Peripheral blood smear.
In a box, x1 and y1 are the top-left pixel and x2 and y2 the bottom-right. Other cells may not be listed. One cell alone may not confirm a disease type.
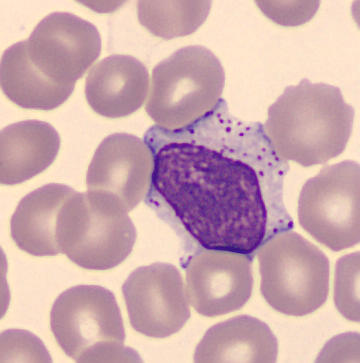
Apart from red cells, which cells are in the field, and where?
Large granular lymphocyte: x1=141 y1=98 x2=287 y2=259